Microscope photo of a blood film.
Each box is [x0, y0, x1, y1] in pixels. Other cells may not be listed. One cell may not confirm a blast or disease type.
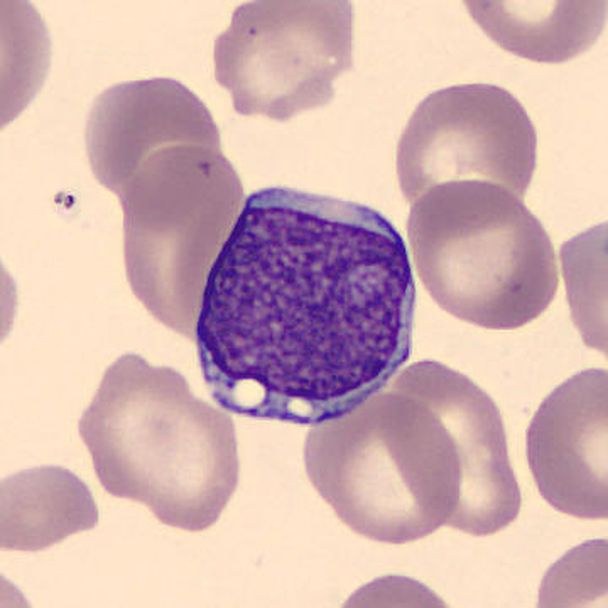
Myeloblast: [192, 187, 418, 426]